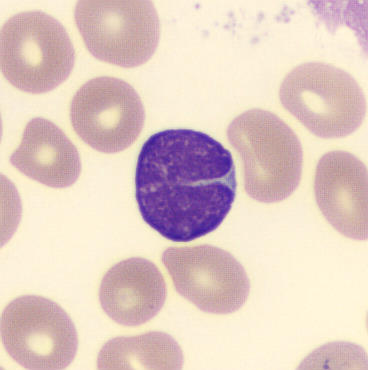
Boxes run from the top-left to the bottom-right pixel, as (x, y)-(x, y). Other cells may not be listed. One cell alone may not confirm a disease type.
Peripheral blood smear.
Mantle cell lymphoma cell: (132, 124)-(239, 243)